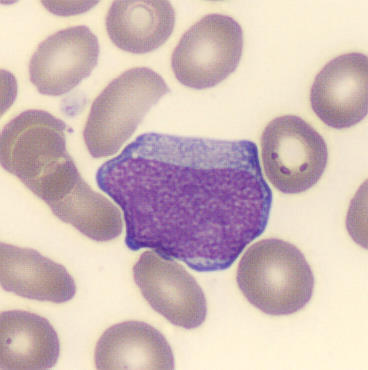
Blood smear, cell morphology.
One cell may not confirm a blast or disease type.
Classified as an undifferentiated blast.